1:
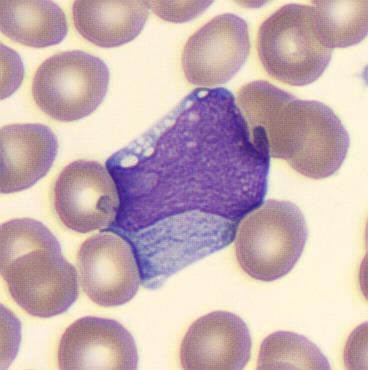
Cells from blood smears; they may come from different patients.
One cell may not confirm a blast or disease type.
Undifferentiated blast.
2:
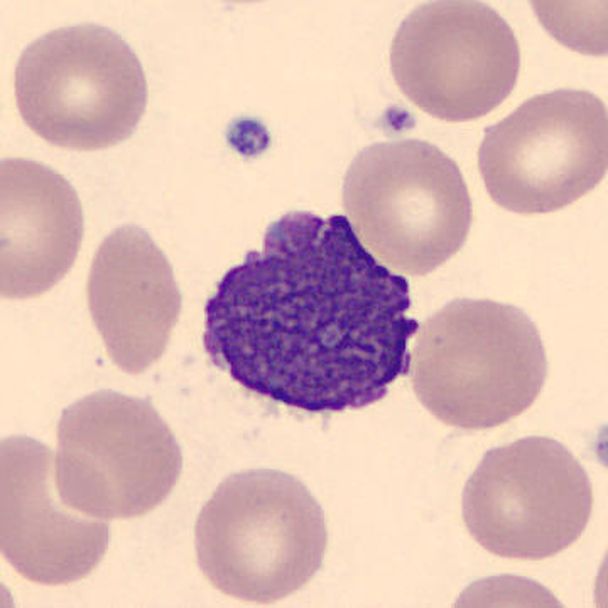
Lysed cell.